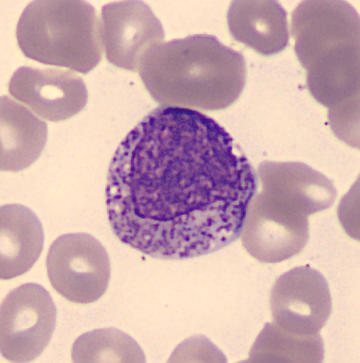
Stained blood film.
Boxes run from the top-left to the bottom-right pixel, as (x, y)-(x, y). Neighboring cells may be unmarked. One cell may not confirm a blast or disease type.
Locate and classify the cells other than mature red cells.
Myelocyte: (101, 104)-(256, 262)